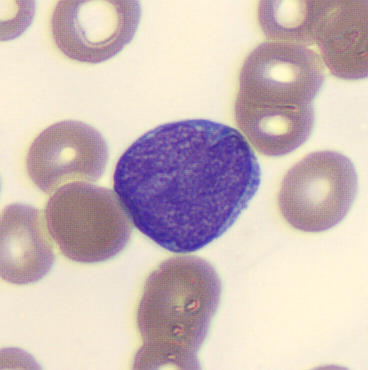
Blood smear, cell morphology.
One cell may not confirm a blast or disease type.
Myeloblast.